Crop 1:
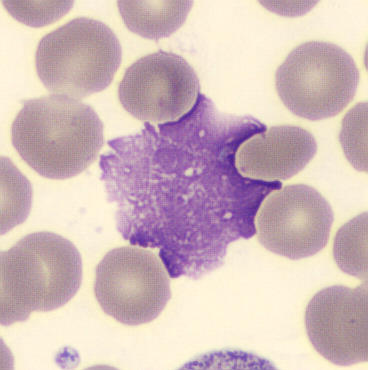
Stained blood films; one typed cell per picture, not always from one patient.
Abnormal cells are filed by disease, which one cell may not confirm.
Lysed cell.
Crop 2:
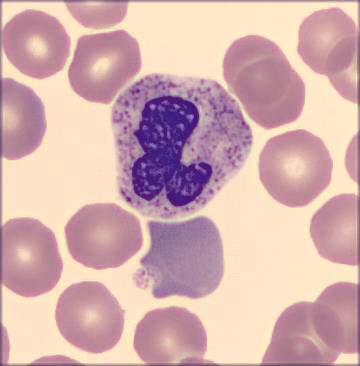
Neutrophil.
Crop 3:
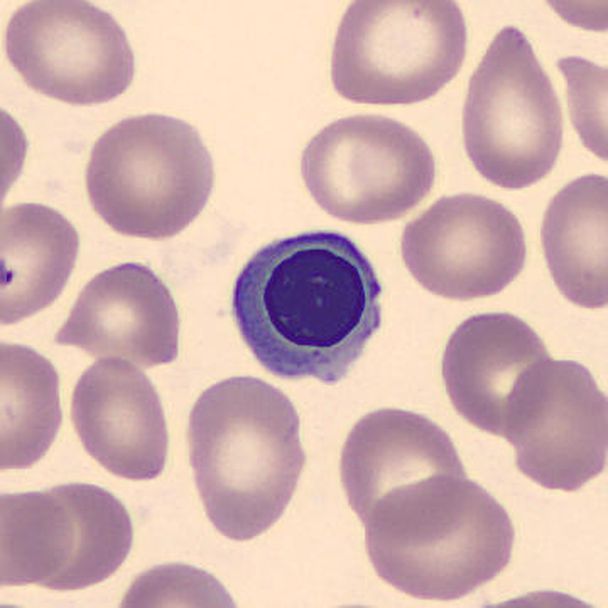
Erythroblast.